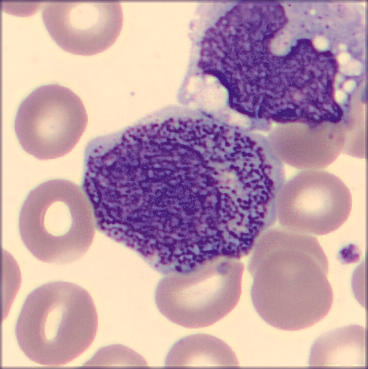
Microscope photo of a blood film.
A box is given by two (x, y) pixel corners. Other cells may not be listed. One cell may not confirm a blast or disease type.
(81, 104)-(279, 278): promyelocyte
(200, 0)-(353, 121): monocyte